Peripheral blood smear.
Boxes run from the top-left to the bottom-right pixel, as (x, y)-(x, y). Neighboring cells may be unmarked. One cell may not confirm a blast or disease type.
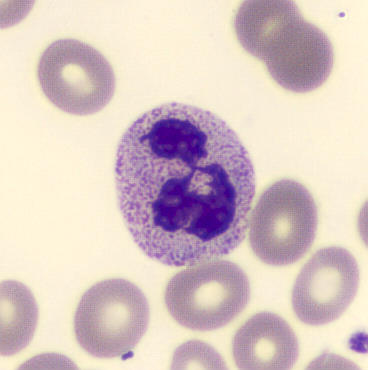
(112, 99)-(257, 268): neutrophil